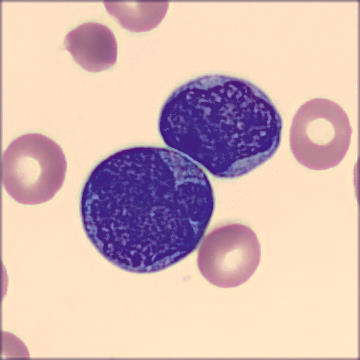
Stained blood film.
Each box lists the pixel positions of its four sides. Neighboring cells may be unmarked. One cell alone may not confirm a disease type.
Acute promyelocytic leukemia (AML-M3) cell: left=78, top=142, right=215, bottom=275
Acute promyelocytic leukemia (AML-M3) cell: left=157, top=69, right=283, bottom=180